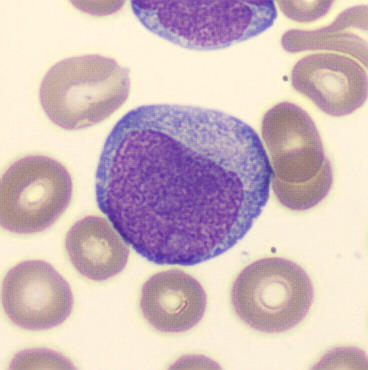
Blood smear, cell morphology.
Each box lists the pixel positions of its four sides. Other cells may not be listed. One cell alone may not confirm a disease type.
Monoblast: left=91, top=97, right=272, bottom=269